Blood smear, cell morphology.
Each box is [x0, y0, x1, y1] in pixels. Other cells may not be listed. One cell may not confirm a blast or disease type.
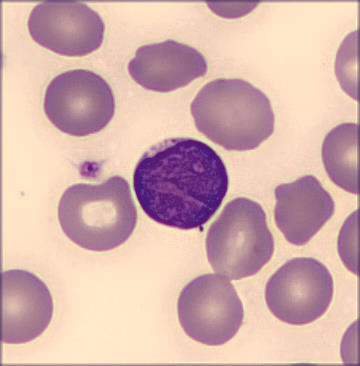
[132, 135, 230, 231]: follicular lymphoma cell